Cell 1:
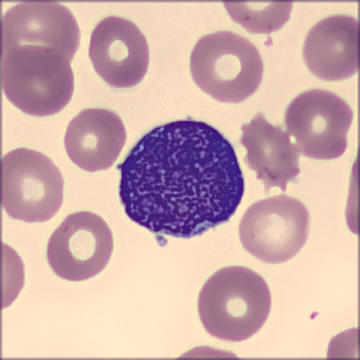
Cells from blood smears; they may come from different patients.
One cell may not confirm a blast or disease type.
Undifferentiated blast.
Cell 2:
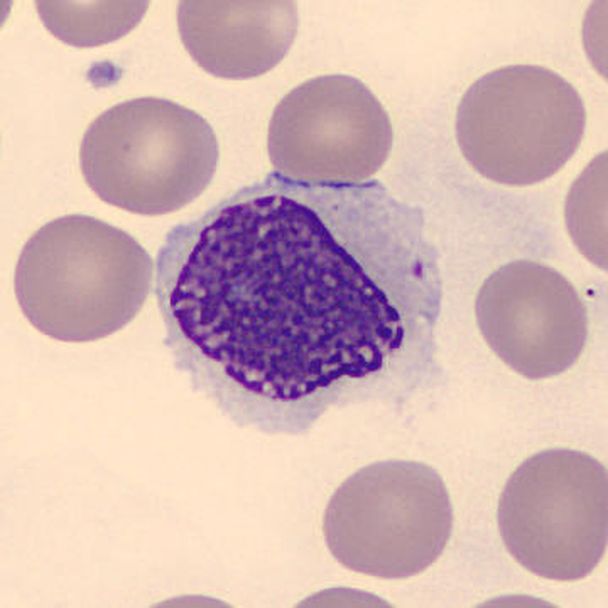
Marginal zone lymphoma cell.
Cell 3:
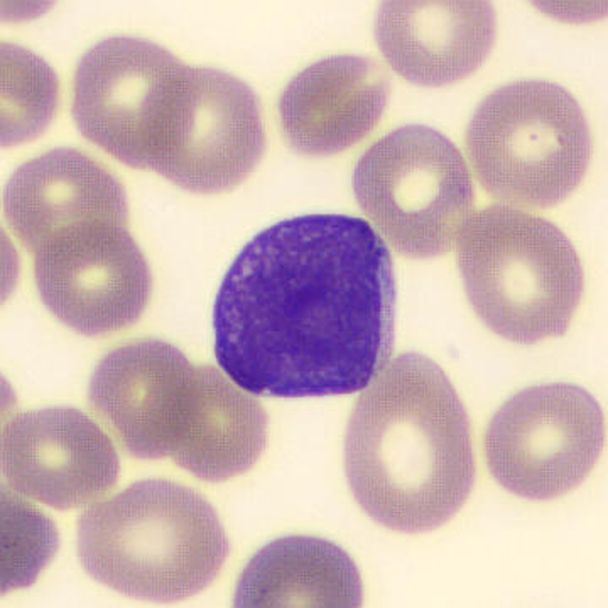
Undifferentiated blast.
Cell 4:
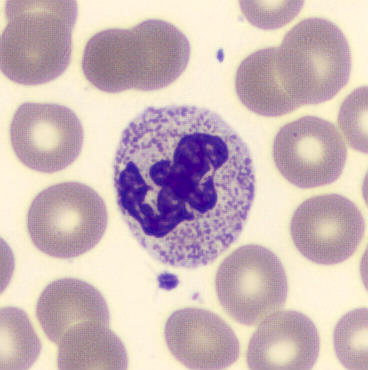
Neutrophil.